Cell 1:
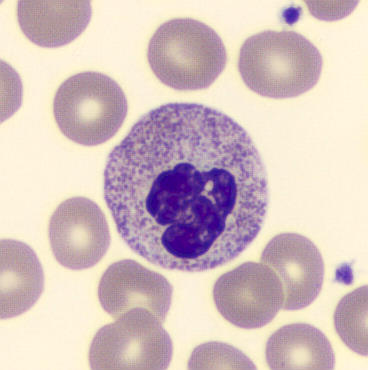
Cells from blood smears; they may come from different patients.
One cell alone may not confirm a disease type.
Neutrophil.
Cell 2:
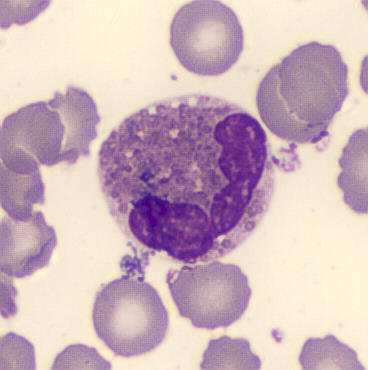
Eosinophil.
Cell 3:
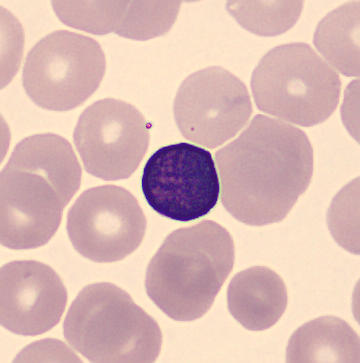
Follicular lymphoma cell.
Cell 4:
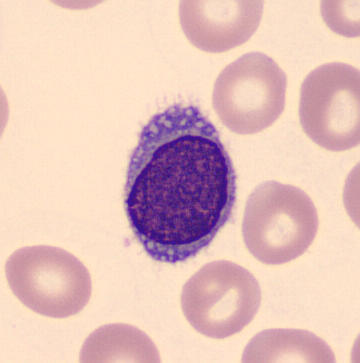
Marginal zone lymphoma cell.